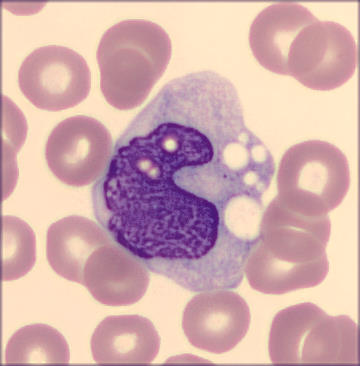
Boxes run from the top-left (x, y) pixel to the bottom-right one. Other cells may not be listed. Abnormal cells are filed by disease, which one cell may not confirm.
Microscope photo of a blood film.
(93, 66) to (275, 294): monocyte